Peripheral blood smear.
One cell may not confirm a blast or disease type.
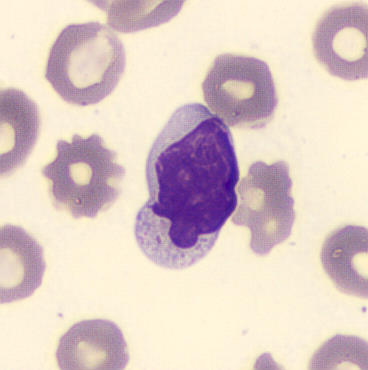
Large granular lymphocyte.